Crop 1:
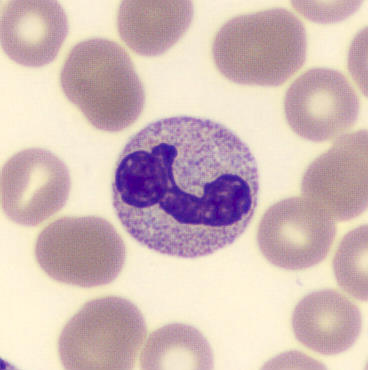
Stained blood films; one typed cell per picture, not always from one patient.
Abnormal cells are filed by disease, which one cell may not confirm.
Neutrophil.
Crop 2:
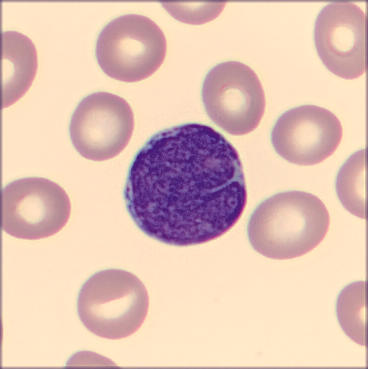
Lymphoblast.
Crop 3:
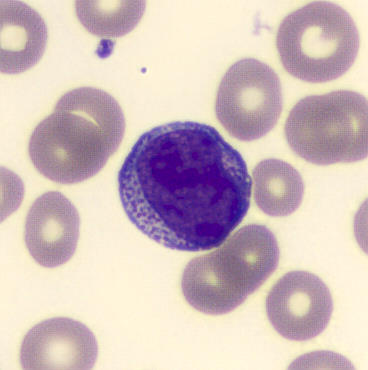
Promyelocyte.